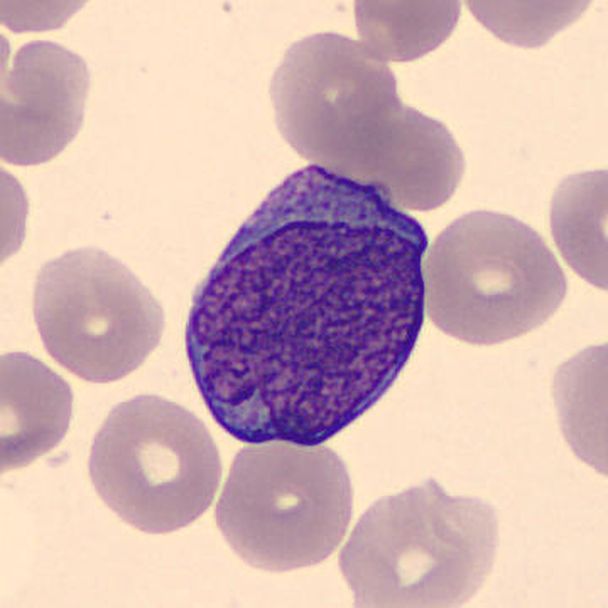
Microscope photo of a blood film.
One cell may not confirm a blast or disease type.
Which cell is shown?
This is a myeloblast.